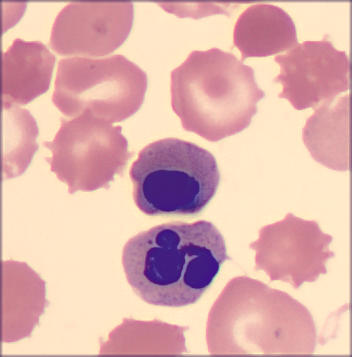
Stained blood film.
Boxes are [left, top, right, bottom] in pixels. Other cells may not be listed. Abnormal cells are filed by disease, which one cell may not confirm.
[121, 219, 228, 308]: erythroblast
[129, 138, 220, 216]: erythroblast